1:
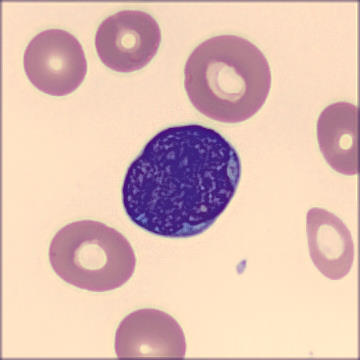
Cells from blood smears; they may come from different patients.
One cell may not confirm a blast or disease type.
Lymphoblast.
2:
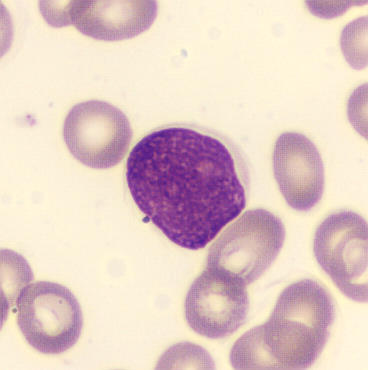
Lymphoblast.
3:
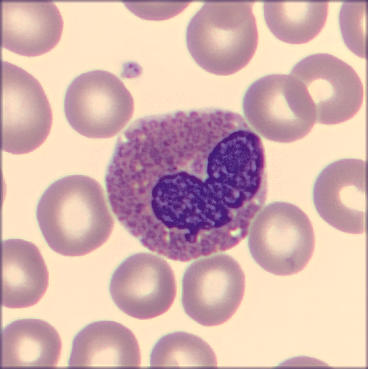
Eosinophil.
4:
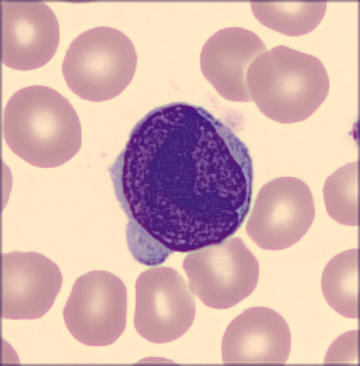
Sézary cell.